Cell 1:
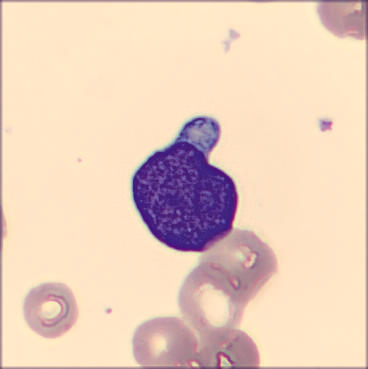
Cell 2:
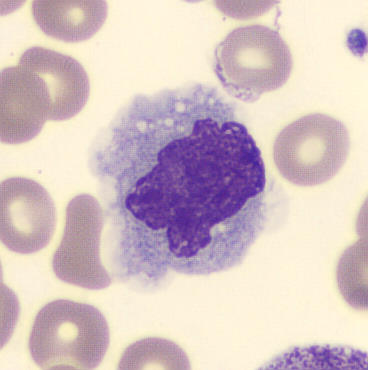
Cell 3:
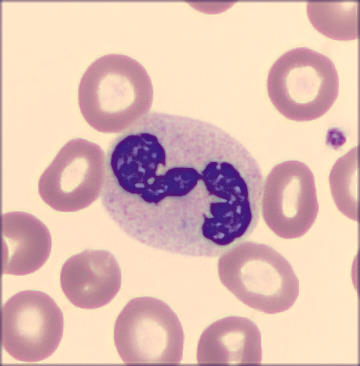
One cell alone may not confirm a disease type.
Stained blood films; one typed cell per picture, not always from one patient.
Cell 1: lymphoblast
Cell 2: monocyte
Cell 3: neutrophil